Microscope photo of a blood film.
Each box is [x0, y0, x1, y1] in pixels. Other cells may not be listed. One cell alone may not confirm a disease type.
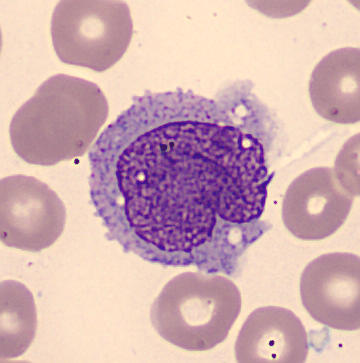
[86, 82, 280, 276]: monoblast